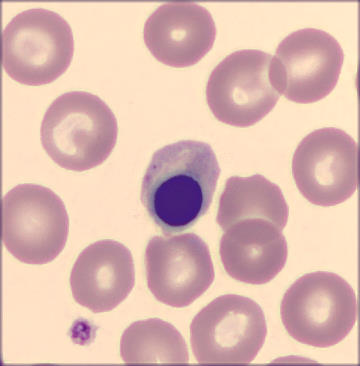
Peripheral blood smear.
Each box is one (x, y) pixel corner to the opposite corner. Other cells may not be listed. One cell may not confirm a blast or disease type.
Erythroblast: (140, 139) to (220, 228)